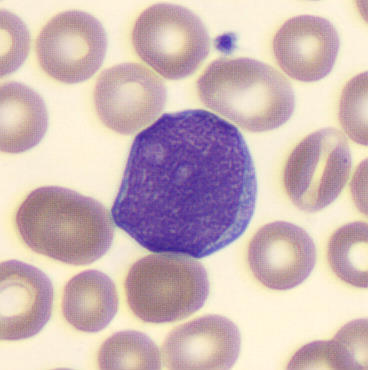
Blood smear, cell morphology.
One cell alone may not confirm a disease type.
Classified as a myeloblast.